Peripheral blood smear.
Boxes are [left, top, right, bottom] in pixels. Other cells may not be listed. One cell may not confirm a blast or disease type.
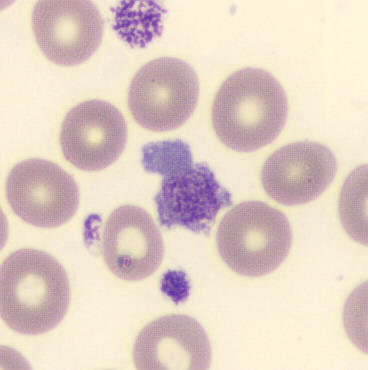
Giant platelet: [139, 138, 229, 235]